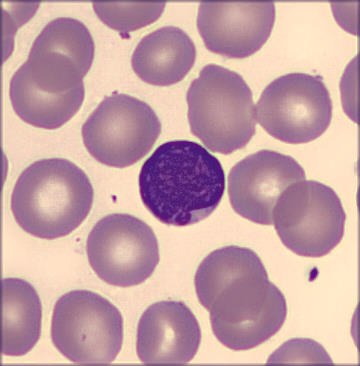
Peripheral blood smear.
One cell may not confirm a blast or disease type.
Follicular lymphoma cell.